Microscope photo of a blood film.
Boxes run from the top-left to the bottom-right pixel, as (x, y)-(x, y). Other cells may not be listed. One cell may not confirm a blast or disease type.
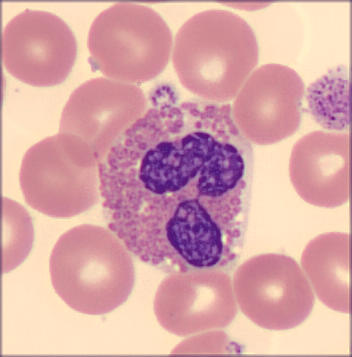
(96, 89)-(255, 273): eosinophil